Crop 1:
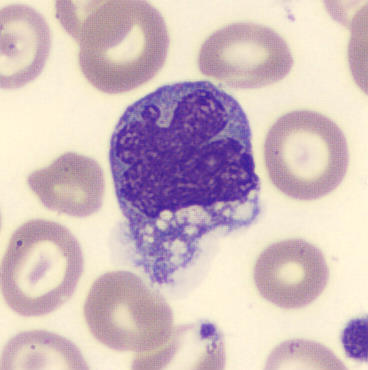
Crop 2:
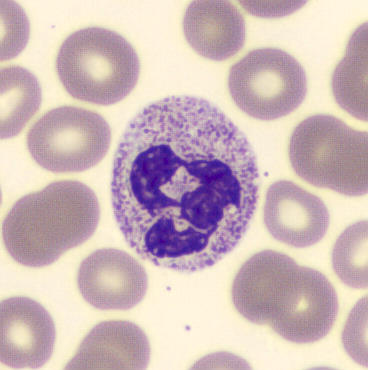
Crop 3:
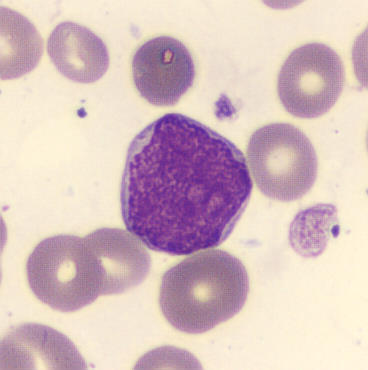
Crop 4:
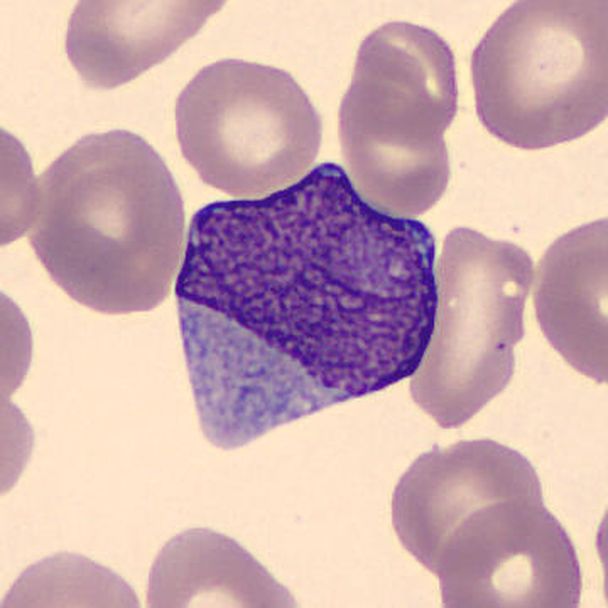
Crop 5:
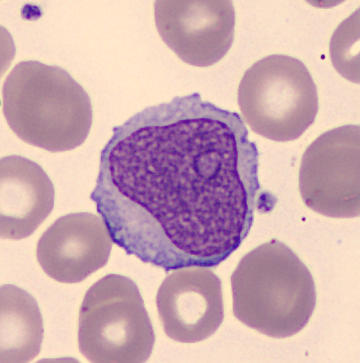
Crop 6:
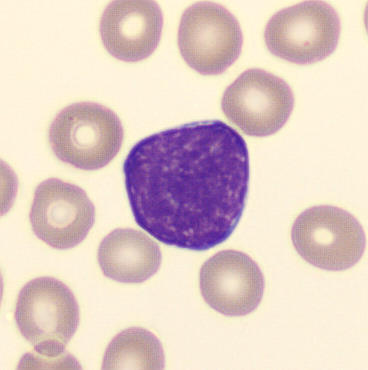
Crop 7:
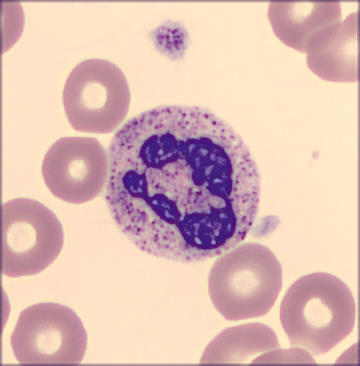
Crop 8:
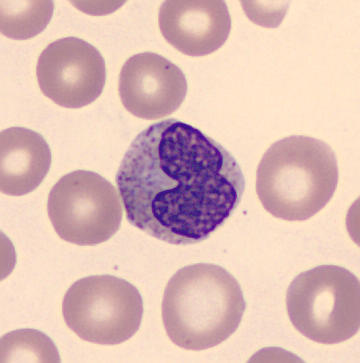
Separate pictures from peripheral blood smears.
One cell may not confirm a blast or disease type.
Crop 1: monocyte
Crop 2: neutrophil
Crop 3: myeloblast
Crop 4: myeloblast
Crop 5: mantle cell lymphoma cell
Crop 6: mantle cell lymphoma cell
Crop 7: neutrophil
Crop 8: metamyelocyte